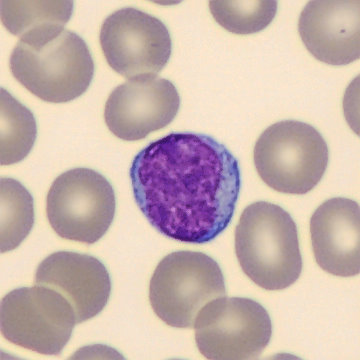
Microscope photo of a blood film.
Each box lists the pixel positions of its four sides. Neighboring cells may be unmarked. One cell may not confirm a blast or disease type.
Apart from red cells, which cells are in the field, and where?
Lymphocyte: left=127, top=128, right=244, bottom=246